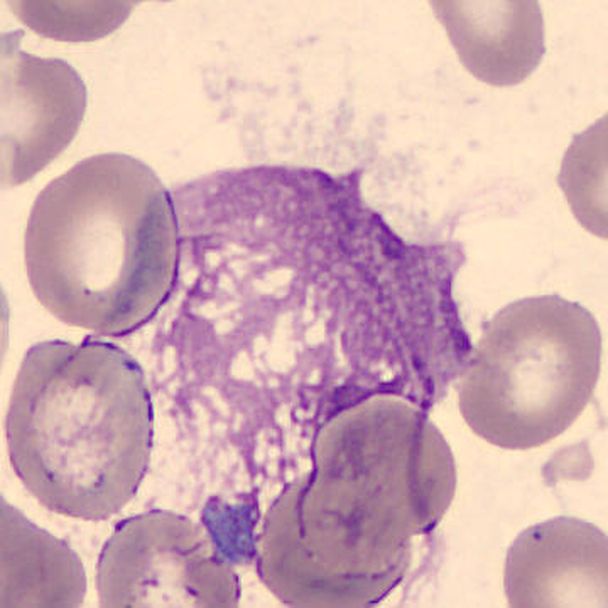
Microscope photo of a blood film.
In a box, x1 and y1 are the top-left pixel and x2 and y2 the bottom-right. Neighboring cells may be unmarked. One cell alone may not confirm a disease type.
Lysed cell: x1=52 y1=152 x2=480 y2=601